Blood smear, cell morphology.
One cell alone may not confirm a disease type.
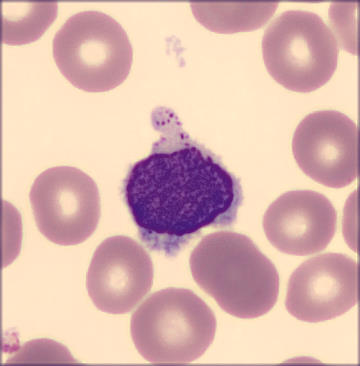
This is a large granular lymphocyte.